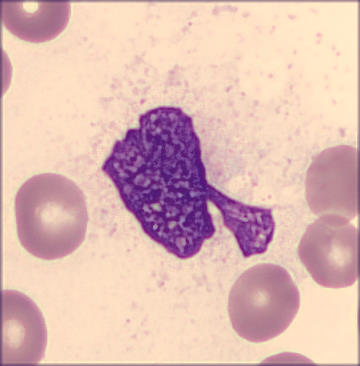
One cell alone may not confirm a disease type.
Microscope photo of a blood film.
Lysed cell.